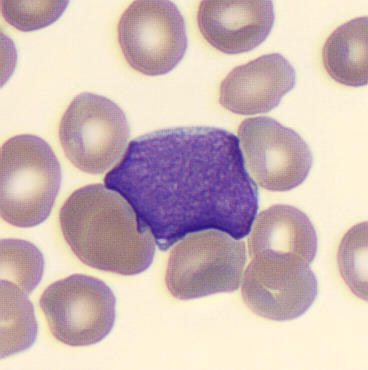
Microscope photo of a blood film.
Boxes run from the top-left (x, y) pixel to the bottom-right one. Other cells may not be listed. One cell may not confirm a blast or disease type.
(103, 121) to (260, 252): undifferentiated blast